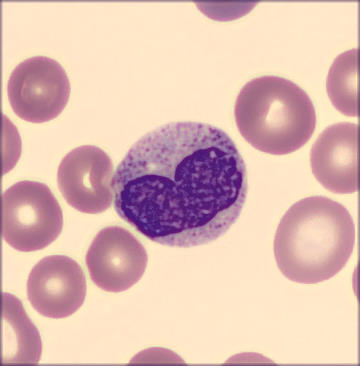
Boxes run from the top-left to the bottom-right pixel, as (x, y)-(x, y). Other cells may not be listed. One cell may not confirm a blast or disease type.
Microscope photo of a blood film.
Metamyelocyte: (110, 119)-(249, 249)